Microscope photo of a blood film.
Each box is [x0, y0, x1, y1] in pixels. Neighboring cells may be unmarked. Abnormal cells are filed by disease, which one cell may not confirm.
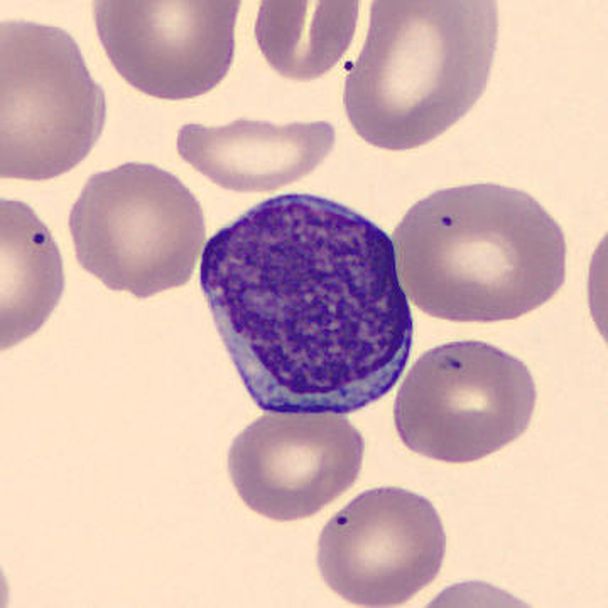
Myeloblast: [199, 191, 417, 419]